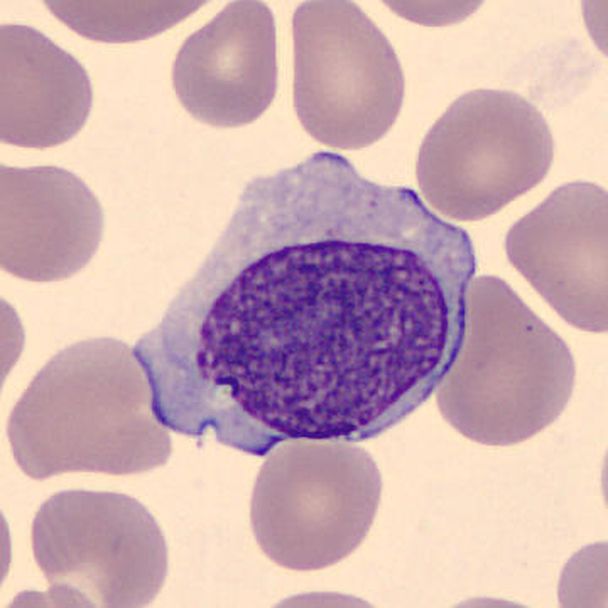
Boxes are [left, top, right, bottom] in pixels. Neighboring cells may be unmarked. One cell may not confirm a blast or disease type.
Blood smear, cell morphology.
Hyperbasophilic/activated lymphocyte: [148, 146, 480, 457]